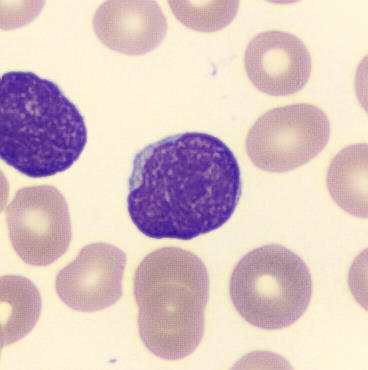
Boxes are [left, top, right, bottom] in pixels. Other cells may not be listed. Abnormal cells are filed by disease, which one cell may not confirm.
Blood smear, cell morphology.
Mantle cell lymphoma cell: [0, 69, 90, 178]
Mantle cell lymphoma cell: [125, 129, 243, 241]